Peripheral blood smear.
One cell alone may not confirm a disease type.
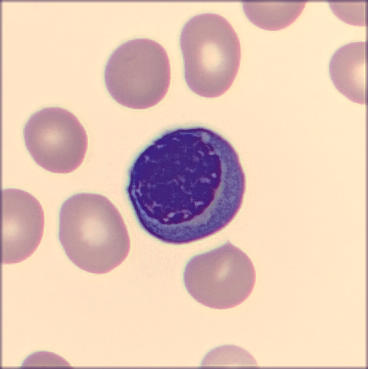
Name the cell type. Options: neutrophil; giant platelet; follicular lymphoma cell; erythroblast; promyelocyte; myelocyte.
Erythroblast.